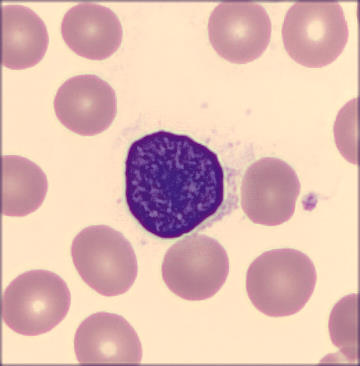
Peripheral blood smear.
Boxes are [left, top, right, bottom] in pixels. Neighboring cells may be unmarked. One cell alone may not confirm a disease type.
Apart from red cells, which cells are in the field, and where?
Lysed cell: [122, 128, 231, 240]